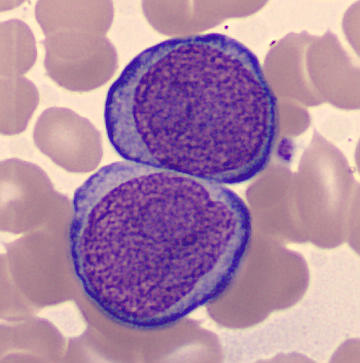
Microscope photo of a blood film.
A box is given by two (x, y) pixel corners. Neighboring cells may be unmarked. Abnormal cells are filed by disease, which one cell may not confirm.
Monoblast: (67, 159)-(248, 330)
Monoblast: (98, 35)-(259, 163)